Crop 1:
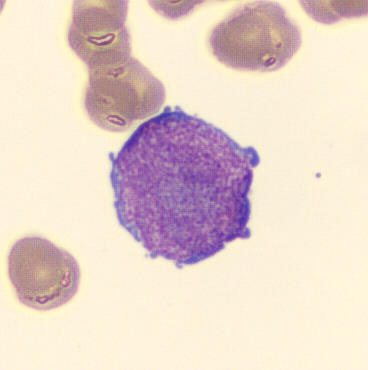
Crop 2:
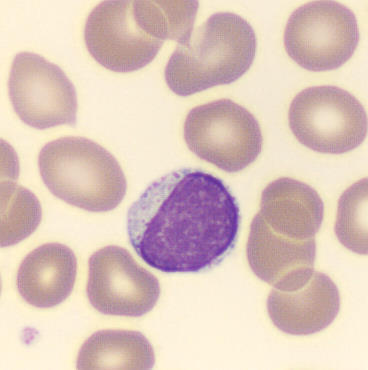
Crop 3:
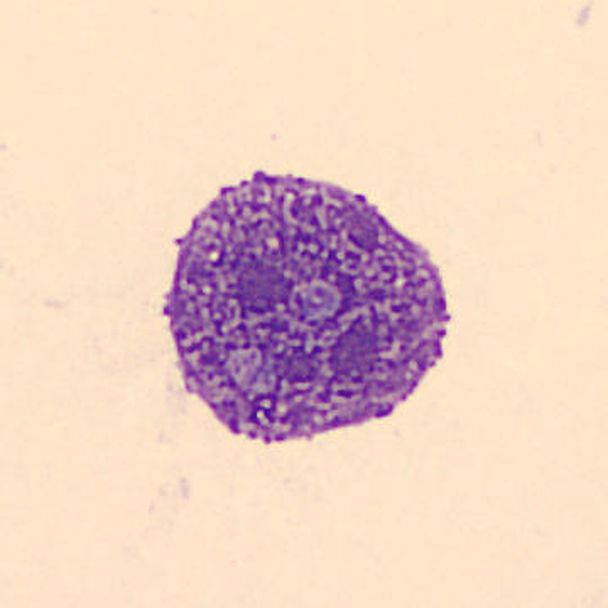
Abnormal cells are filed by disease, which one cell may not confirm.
Separate pictures from peripheral blood smears.
Crop 1: acute promyelocytic leukemia (AML-M3) cell
Crop 2: large granular lymphocyte
Crop 3: lysed cell